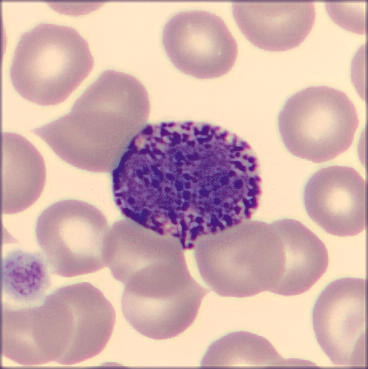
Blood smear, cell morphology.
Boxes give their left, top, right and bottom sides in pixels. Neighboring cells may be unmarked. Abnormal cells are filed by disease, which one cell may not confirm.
left=110, top=116, right=262, bottom=249: basophil